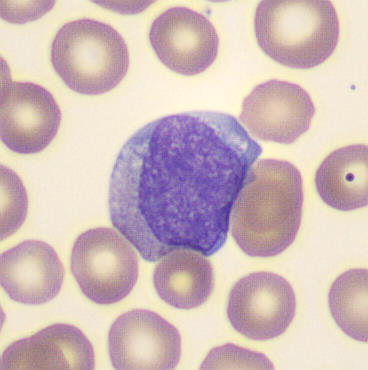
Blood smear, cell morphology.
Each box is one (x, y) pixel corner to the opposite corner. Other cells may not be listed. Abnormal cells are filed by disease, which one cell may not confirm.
Myeloblast: (102, 107) to (260, 265)